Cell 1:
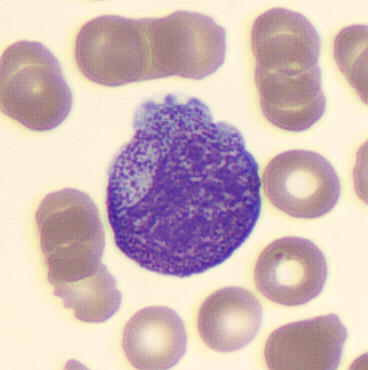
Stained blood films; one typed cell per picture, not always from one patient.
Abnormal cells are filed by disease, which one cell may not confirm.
Promyelocyte.
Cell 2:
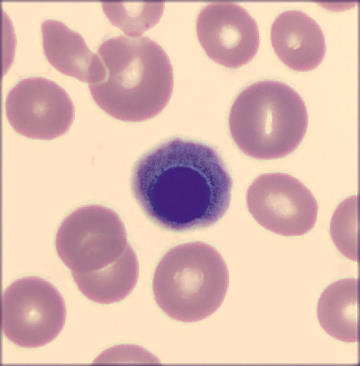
Erythroblast.
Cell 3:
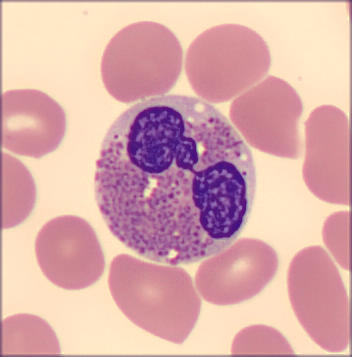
Eosinophil.